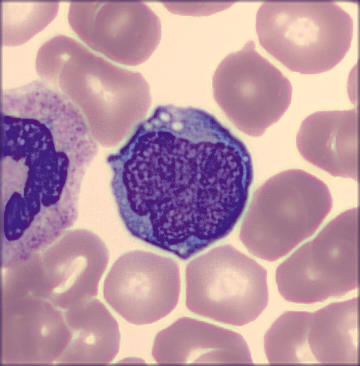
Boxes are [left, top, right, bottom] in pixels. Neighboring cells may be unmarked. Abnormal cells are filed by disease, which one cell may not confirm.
Stained blood film.
[0, 84, 94, 265]: neutrophil
[105, 101, 253, 260]: hyperbasophilic/activated lymphocyte